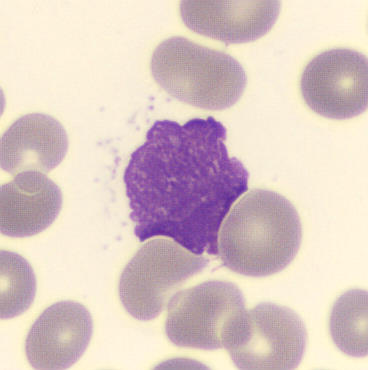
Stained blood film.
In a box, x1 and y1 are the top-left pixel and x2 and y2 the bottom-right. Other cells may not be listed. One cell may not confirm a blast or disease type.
x1=122 y1=115 x2=250 y2=259: lysed cell